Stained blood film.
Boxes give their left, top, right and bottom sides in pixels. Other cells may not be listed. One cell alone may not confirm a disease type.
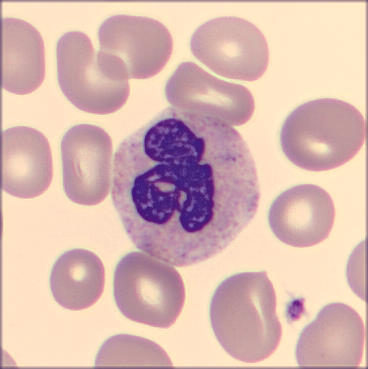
Neutrophil: left=110, top=107, right=259, bottom=269